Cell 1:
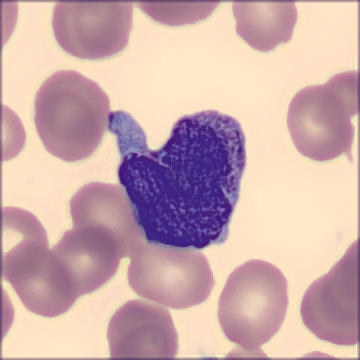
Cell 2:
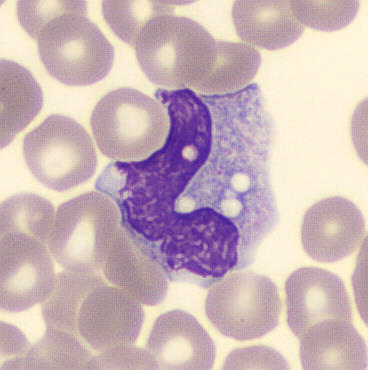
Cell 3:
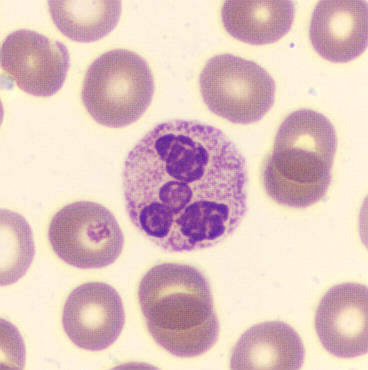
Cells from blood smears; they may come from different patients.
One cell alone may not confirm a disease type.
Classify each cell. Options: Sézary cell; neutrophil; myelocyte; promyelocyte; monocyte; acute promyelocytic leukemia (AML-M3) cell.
Cell 1: acute promyelocytic leukemia (AML-M3) cell
Cell 2: monocyte
Cell 3: neutrophil